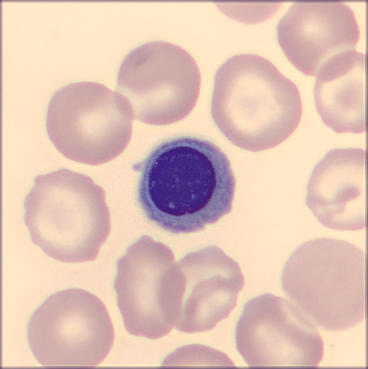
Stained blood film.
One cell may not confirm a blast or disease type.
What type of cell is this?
Erythroblast.